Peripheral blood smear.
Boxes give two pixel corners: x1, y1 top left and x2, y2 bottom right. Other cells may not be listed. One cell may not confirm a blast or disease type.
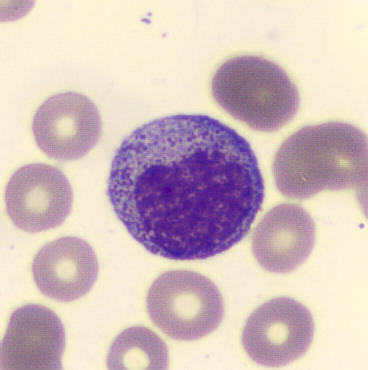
x1=104 y1=110 x2=267 y2=262: promyelocyte